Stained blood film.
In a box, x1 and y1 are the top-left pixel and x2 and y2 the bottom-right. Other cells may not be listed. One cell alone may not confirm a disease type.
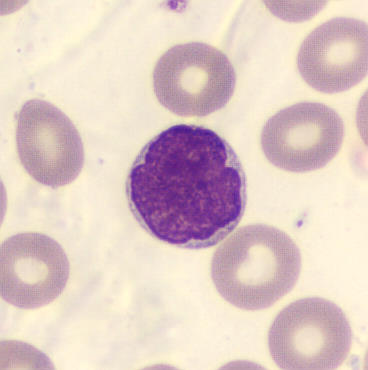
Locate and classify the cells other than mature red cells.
Mantle cell lymphoma cell: x1=125 y1=121 x2=249 y2=252